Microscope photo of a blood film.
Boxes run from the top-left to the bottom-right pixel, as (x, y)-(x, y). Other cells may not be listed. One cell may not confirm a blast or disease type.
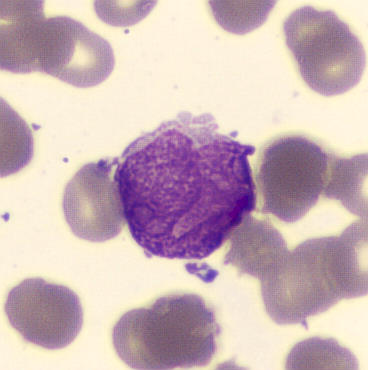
(112, 111)-(257, 260): acute promyelocytic leukemia (AML-M3) cell